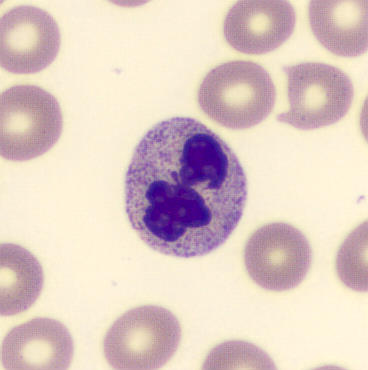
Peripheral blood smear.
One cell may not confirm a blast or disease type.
Neutrophil.